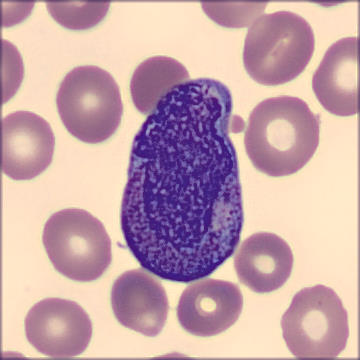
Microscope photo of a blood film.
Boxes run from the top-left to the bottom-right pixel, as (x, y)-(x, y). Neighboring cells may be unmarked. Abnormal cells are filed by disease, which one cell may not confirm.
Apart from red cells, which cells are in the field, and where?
Acute promyelocytic leukemia (AML-M3) cell: (118, 76)-(247, 284)